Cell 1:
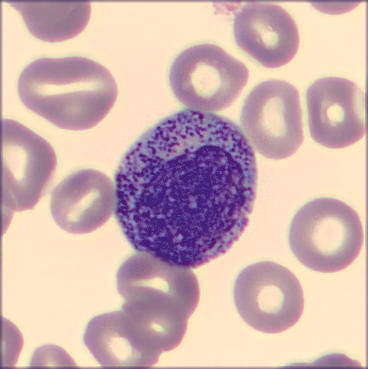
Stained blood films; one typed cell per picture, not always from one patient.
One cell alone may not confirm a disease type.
Myelocyte.
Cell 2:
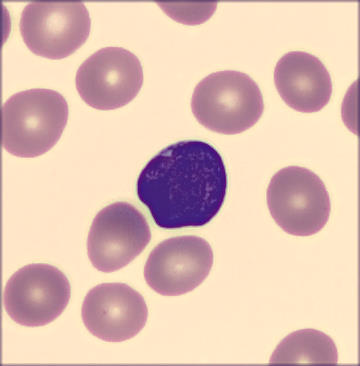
Follicular lymphoma cell.
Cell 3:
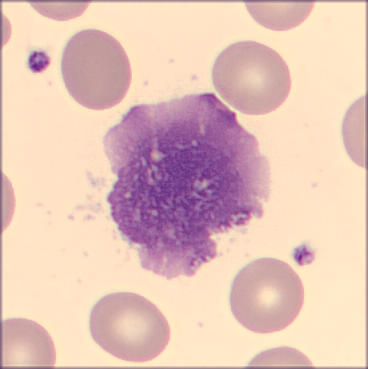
Lysed cell.
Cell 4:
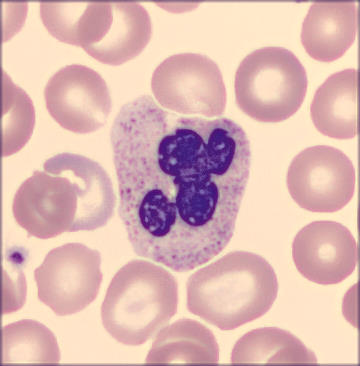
Neutrophil.
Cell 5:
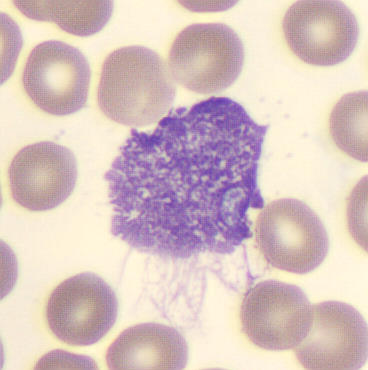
Lysed cell.
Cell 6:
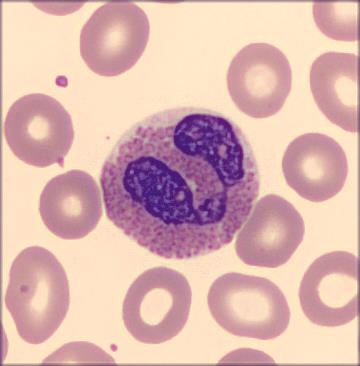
Eosinophil.